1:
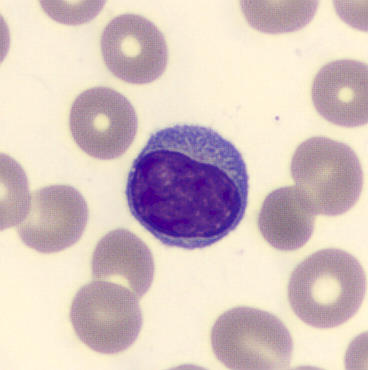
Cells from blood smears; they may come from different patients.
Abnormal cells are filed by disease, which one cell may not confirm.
Lymphocyte.
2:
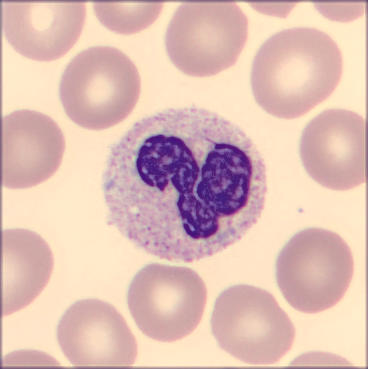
Neutrophil.
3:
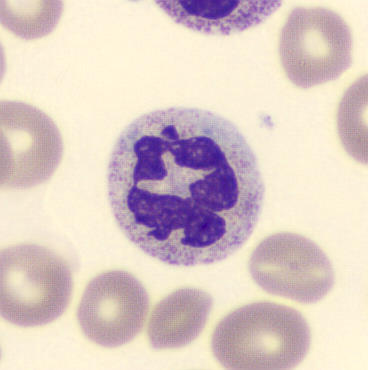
Neutrophil.